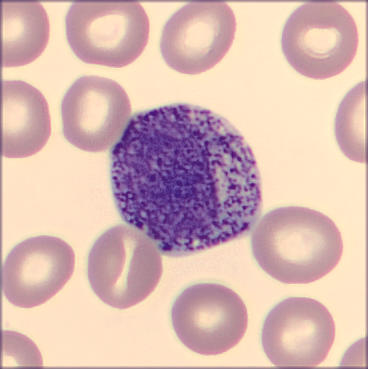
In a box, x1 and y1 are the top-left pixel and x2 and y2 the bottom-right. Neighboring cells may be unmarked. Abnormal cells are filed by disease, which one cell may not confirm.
Stained blood film.
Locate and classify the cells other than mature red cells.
Myelocyte: x1=106 y1=100 x2=262 y2=257